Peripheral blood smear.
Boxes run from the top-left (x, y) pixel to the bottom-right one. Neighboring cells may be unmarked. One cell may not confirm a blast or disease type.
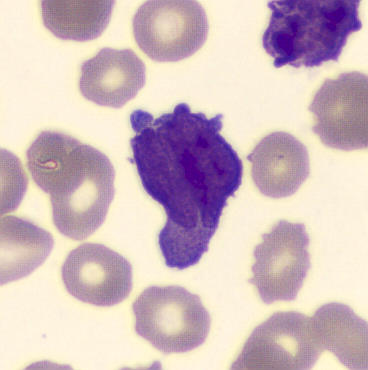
Acute promyelocytic leukemia (AML-M3) cell: (128, 100) to (246, 270)